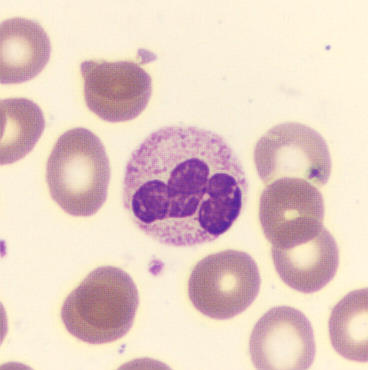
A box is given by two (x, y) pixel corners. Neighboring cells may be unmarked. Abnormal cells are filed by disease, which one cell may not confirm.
Blood smear, cell morphology.
Neutrophil: (120, 123)-(249, 250)